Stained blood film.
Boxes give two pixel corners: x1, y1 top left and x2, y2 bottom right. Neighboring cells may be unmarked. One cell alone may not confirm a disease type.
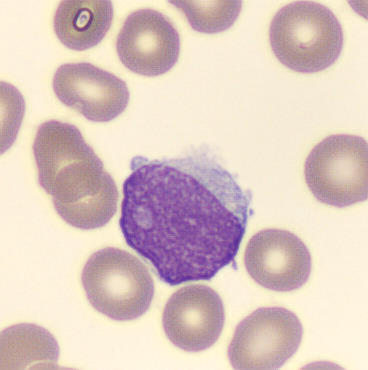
Undifferentiated blast: x1=115 y1=143 x2=254 y2=287